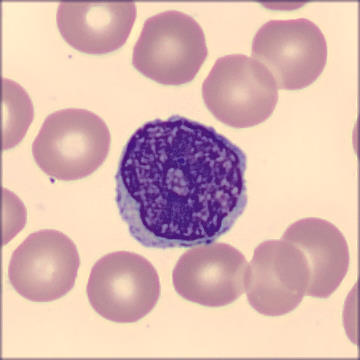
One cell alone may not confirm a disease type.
Peripheral blood smear.
The cell is a mantle cell lymphoma cell.